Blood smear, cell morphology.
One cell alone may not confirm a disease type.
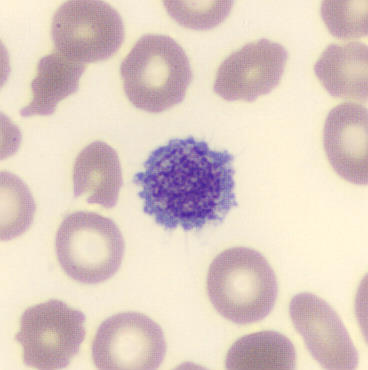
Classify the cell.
This is a giant platelet.